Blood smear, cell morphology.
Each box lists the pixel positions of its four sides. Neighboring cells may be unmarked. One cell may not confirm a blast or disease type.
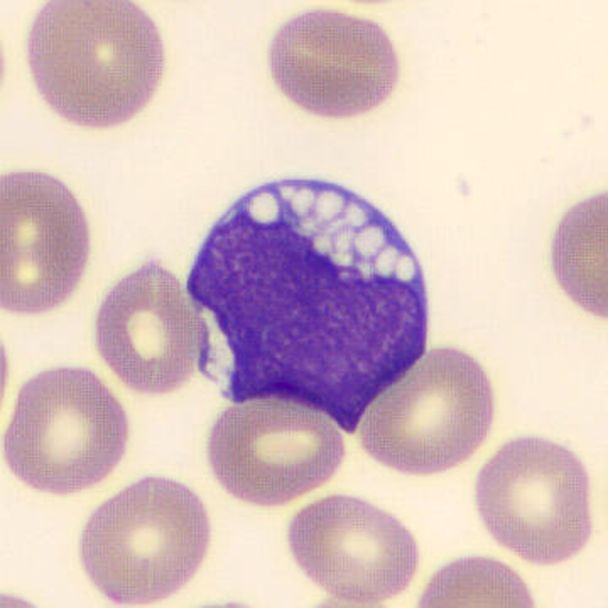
left=177, top=176, right=436, bottom=435: myeloblast